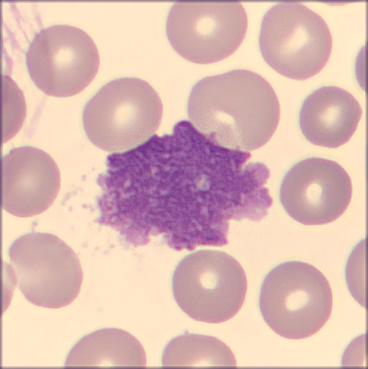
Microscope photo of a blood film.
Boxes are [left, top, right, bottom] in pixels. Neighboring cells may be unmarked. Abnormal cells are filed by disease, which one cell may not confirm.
Lysed cell: [95, 120, 269, 254]